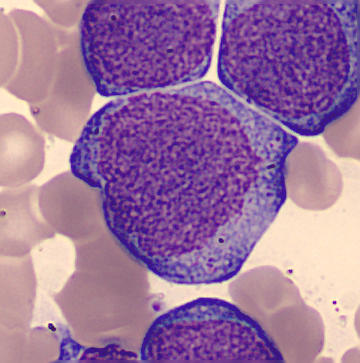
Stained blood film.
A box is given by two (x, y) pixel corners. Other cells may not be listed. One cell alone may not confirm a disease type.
3 cells are marked: monoblast (3).
(74, 80)-(295, 286): monoblast
(76, 0)-(222, 100): monoblast
(214, 0)-(360, 136): monoblast